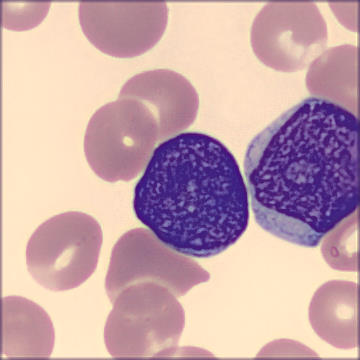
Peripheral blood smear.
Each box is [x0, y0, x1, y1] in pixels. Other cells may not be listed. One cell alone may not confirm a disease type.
Undifferentiated blast: [132, 131, 251, 258]
Undifferentiated blast: [244, 97, 359, 247]